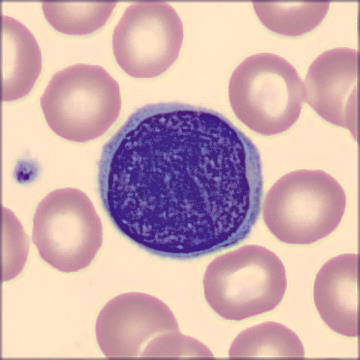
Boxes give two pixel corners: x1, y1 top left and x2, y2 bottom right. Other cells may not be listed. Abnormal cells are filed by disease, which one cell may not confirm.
Microscope photo of a blood film.
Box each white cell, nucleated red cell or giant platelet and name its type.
Sézary cell: x1=95 y1=100 x2=265 y2=261